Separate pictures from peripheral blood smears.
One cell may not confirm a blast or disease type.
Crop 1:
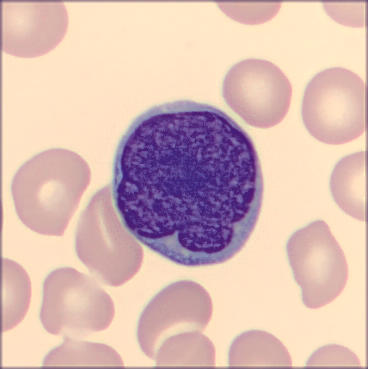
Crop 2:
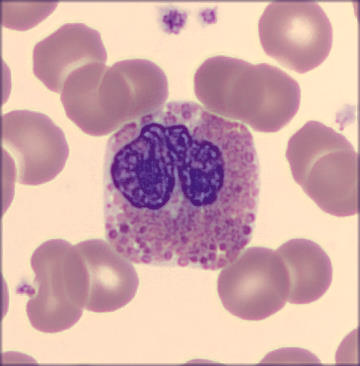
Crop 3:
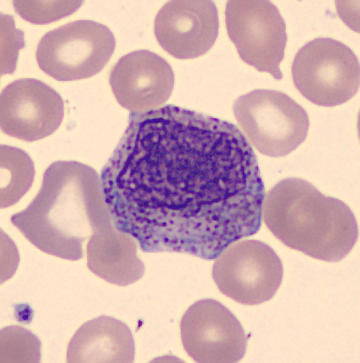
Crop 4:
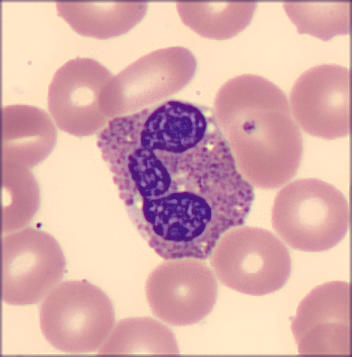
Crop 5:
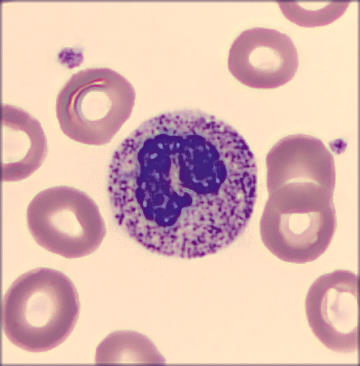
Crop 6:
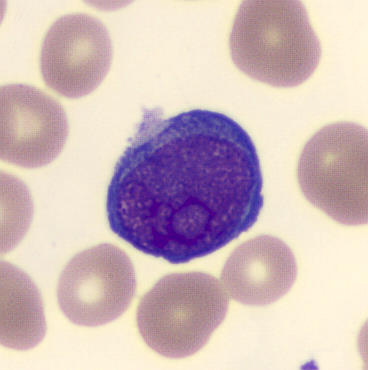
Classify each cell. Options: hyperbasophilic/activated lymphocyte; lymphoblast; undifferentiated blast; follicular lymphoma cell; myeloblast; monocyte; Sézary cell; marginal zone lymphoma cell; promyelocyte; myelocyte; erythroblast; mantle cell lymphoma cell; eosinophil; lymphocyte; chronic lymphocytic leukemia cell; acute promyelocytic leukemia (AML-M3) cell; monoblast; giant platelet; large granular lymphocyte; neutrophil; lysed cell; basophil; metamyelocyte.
Crop 1: Sézary cell
Crop 2: eosinophil
Crop 3: myelocyte
Crop 4: eosinophil
Crop 5: neutrophil
Crop 6: monoblast